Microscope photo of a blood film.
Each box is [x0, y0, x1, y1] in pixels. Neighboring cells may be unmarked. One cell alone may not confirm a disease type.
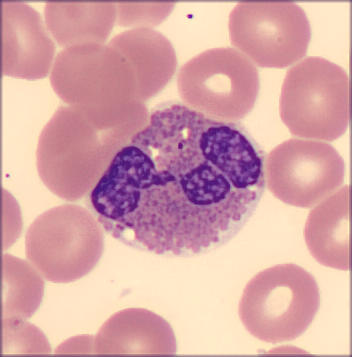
Eosinophil: [87, 102, 266, 260]